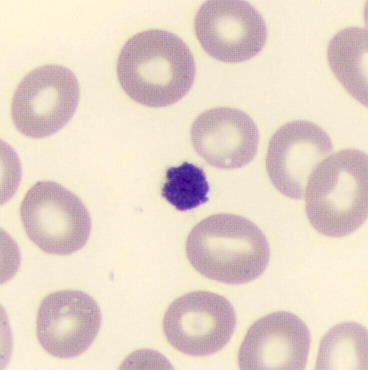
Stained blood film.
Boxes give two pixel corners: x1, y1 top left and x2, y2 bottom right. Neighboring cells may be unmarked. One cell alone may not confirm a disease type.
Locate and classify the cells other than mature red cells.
Giant platelet: x1=155 y1=154 x2=216 y2=217